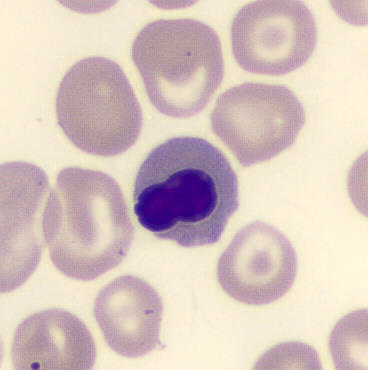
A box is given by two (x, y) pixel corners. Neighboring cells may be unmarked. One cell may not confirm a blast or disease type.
Stained blood film.
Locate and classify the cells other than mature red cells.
Erythroblast: (132, 134)-(240, 248)